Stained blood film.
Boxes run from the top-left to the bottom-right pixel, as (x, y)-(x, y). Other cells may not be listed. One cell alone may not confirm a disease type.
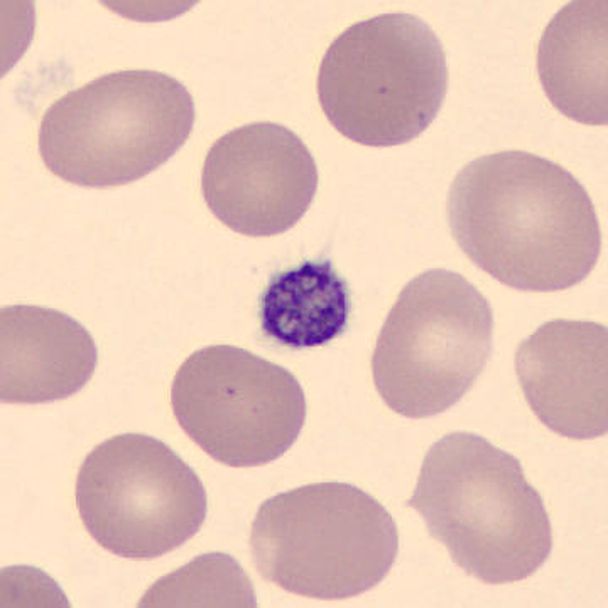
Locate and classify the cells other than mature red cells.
Giant platelet: (250, 256)-(342, 364)